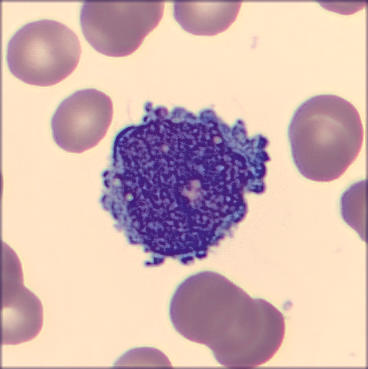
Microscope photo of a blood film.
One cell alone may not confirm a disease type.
Lymphoblast.